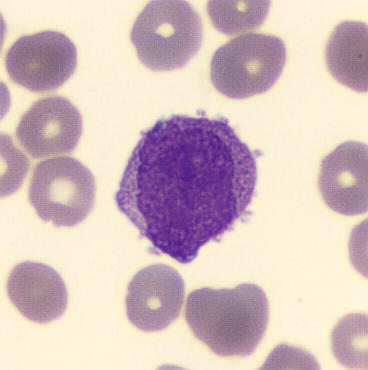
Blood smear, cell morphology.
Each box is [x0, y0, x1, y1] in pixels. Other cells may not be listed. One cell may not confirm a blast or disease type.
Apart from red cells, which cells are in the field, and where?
Acute promyelocytic leukemia (AML-M3) cell: [114, 109, 259, 265]